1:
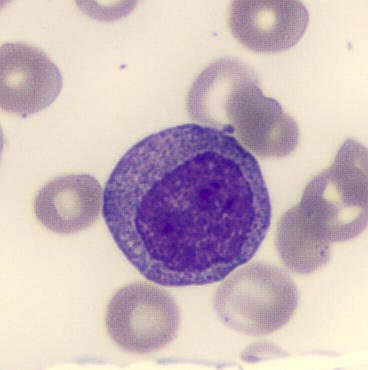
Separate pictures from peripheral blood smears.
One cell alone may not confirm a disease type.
Promyelocyte.
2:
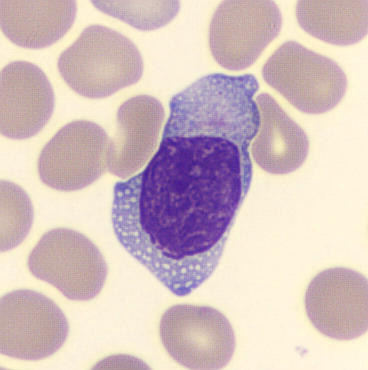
Hyperbasophilic/activated lymphocyte.
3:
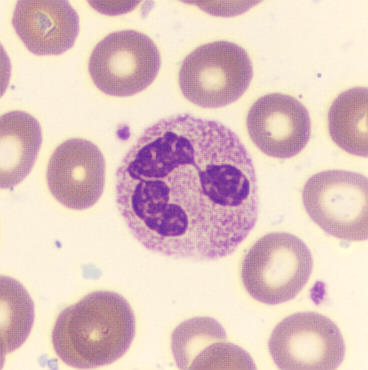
Neutrophil.